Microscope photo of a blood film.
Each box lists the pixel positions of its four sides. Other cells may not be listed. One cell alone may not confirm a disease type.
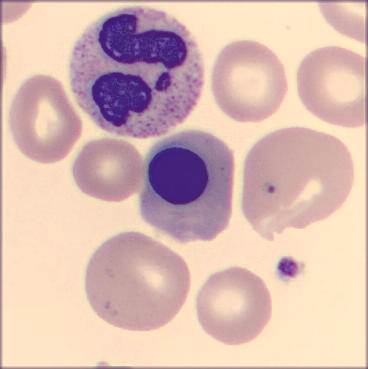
Neutrophil: left=67, top=4, right=205, bottom=140
Erythroblast: left=138, top=128, right=235, bottom=243